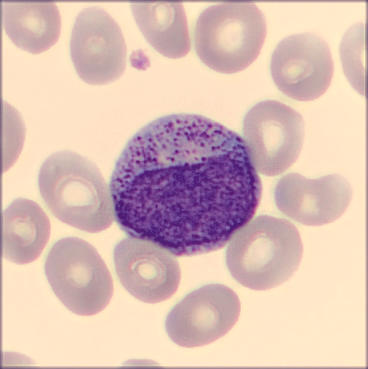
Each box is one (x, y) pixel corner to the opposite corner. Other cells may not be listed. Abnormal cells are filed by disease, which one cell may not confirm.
Blood smear, cell morphology.
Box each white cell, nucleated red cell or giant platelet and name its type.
Myelocyte: (106, 107) to (261, 258)